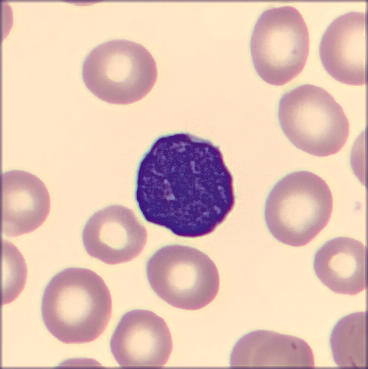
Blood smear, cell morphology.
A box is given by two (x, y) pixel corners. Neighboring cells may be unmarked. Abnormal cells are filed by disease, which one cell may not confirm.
Lymphoblast: (133, 129)-(235, 238)